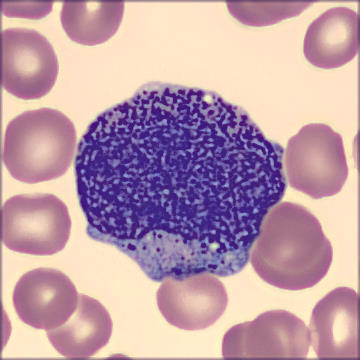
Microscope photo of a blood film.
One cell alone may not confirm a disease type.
The cell is a promyelocyte.